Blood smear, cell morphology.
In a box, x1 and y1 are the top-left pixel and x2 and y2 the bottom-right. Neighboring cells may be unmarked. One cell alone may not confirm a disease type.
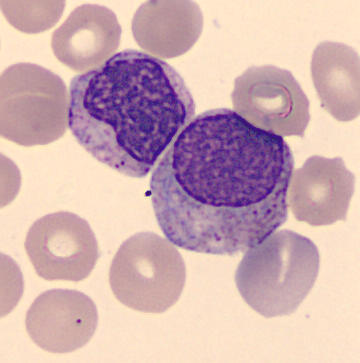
Myelocyte: x1=66 y1=47 x2=195 y2=180
Myelocyte: x1=146 y1=107 x2=295 y2=257